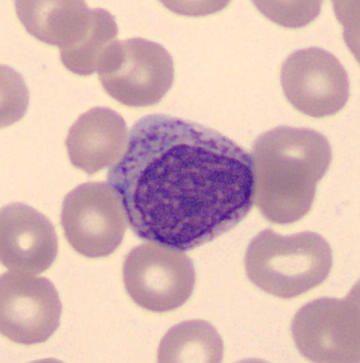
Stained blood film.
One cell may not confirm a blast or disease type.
The cell is a myelocyte.